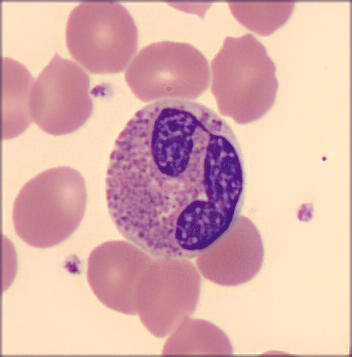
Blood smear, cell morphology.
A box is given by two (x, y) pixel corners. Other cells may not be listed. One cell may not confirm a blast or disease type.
(104, 96)-(246, 259): eosinophil